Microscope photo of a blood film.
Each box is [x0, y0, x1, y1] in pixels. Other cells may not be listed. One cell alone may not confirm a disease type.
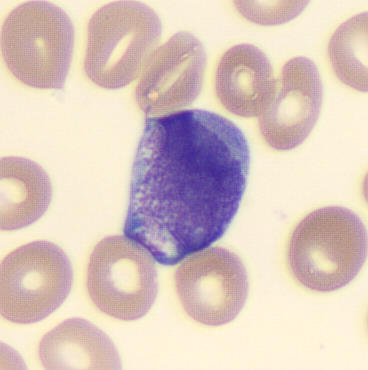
Undifferentiated blast: [118, 105, 257, 267]